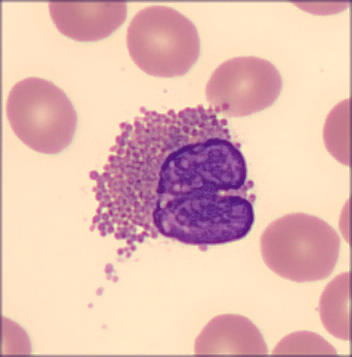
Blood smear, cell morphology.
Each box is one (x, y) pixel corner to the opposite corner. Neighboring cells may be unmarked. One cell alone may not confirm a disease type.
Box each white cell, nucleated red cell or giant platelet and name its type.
Eosinophil: (90, 101) to (256, 253)